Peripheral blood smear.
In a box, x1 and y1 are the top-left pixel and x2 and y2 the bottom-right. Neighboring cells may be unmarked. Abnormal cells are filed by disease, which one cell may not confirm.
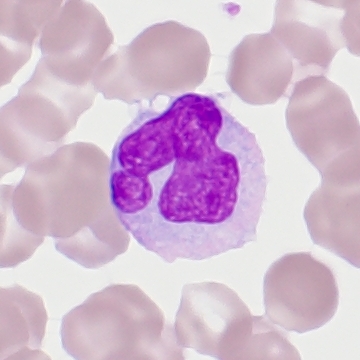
Monocyte: x1=106 y1=88 x2=271 y2=265